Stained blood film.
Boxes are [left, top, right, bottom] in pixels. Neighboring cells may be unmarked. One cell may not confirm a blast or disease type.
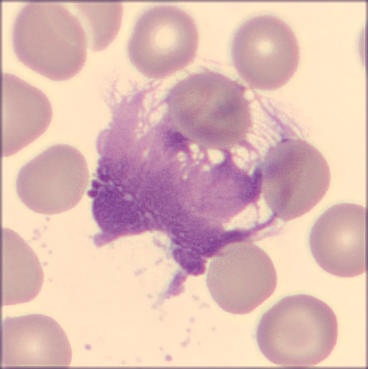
[95, 79, 262, 271]: lysed cell